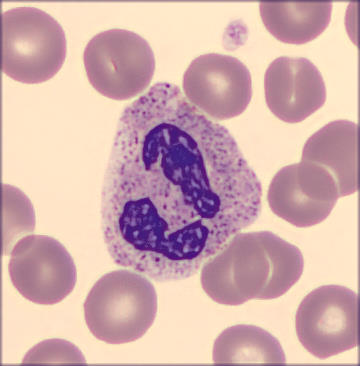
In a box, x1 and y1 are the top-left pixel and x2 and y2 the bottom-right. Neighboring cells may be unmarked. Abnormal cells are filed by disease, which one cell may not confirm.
Blood smear, cell morphology.
Neutrophil: x1=97 y1=78 x2=259 y2=284